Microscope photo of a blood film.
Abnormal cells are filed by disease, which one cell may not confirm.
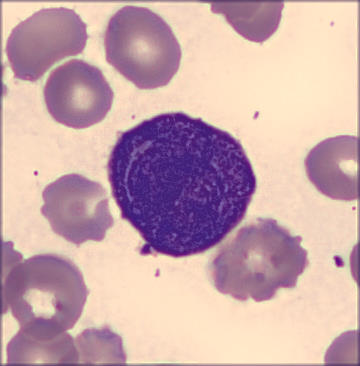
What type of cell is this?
Acute promyelocytic leukemia (AML-M3) cell.